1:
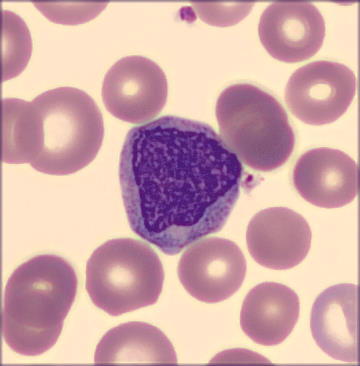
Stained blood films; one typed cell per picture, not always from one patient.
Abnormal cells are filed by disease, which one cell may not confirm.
Myelocyte.
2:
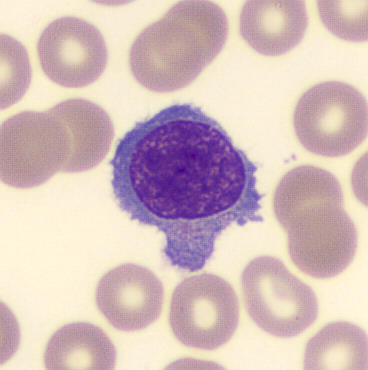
Hyperbasophilic/activated lymphocyte.